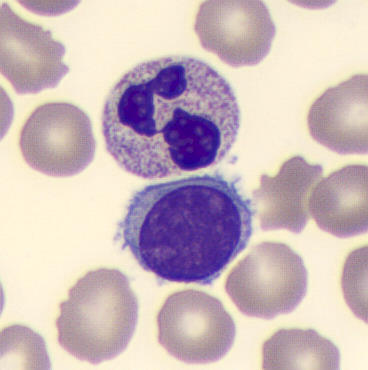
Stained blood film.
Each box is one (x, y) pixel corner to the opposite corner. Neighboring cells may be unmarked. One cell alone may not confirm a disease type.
(88, 40) to (238, 168): neutrophil